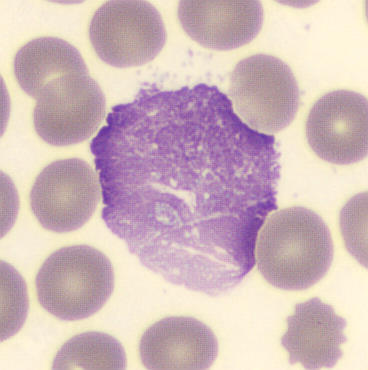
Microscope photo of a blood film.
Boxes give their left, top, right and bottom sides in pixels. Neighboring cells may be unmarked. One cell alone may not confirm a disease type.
left=89, top=71, right=284, bottom=302: lysed cell